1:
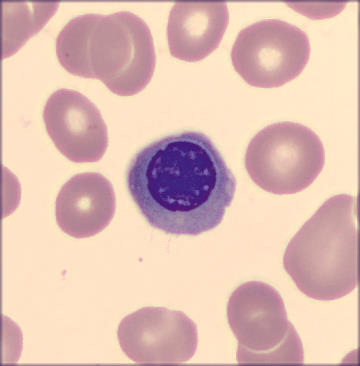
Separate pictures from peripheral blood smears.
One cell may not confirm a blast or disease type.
Erythroblast.
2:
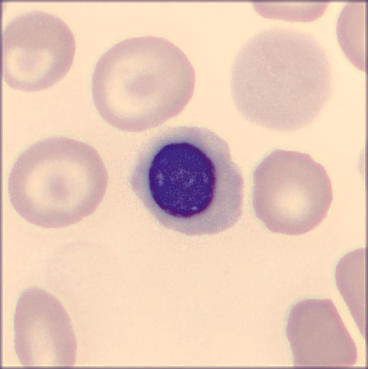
Erythroblast.
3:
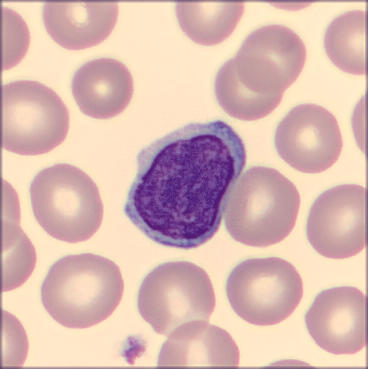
Chronic lymphocytic leukemia cell.